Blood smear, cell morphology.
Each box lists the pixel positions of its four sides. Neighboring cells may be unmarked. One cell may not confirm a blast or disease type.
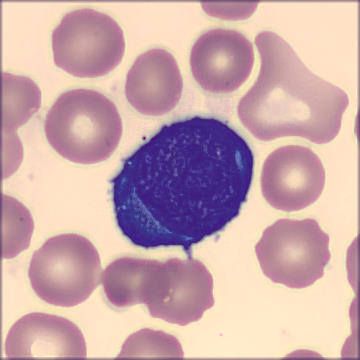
left=107, top=114, right=255, bottom=251: lymphoblast